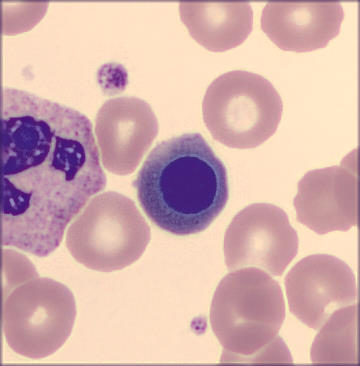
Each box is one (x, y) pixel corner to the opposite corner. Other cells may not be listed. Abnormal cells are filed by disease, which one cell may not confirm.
Stained blood film.
(0, 86) to (105, 256): neutrophil
(135, 134) to (230, 236): erythroblast